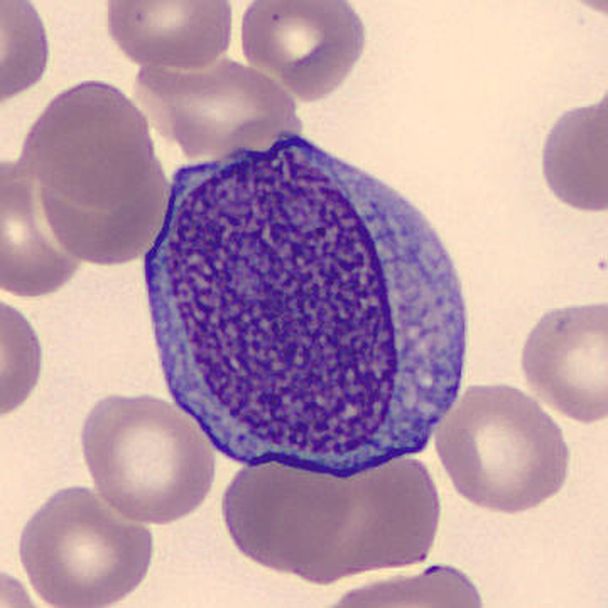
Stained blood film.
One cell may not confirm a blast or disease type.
This is a monoblast.